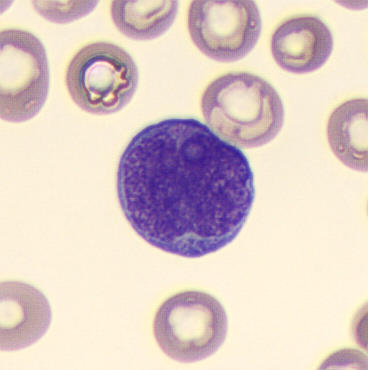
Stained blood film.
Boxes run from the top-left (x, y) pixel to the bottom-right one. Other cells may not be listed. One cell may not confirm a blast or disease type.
Acute promyelocytic leukemia (AML-M3) cell: (113, 114) to (258, 262)